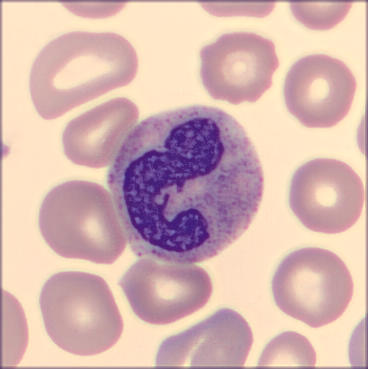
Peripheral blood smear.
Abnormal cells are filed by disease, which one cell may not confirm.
Cell type: neutrophil.